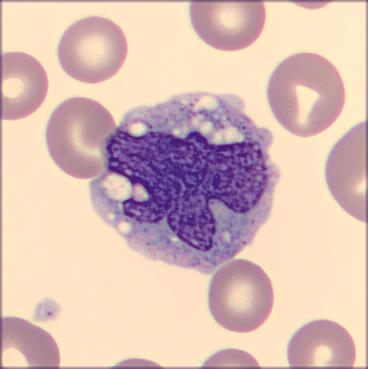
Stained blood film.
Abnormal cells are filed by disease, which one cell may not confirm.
Monocyte.